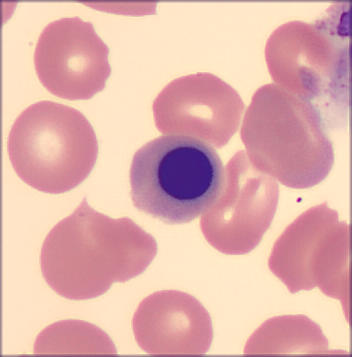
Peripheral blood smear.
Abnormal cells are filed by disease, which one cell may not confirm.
Classified as an erythroblast.